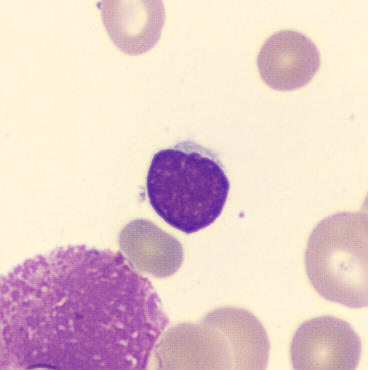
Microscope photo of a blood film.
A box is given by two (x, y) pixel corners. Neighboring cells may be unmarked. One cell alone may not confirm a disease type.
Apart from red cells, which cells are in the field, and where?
Lysed cell: (0, 243)-(156, 370)
Follicular lymphoma cell: (144, 136)-(232, 235)